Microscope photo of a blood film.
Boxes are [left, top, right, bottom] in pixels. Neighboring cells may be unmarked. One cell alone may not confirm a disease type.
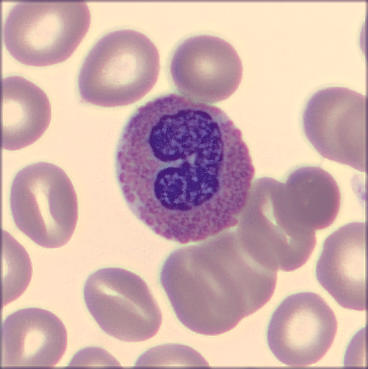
[113, 92, 253, 245]: eosinophil